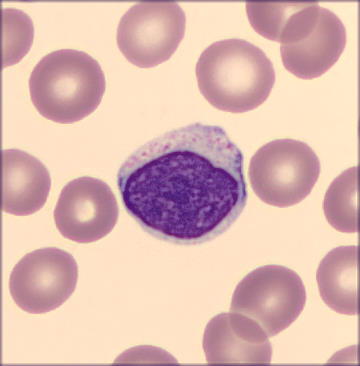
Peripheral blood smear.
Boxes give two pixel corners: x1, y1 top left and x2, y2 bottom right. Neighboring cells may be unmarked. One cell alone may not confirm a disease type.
x1=117 y1=120 x2=248 y2=247: large granular lymphocyte